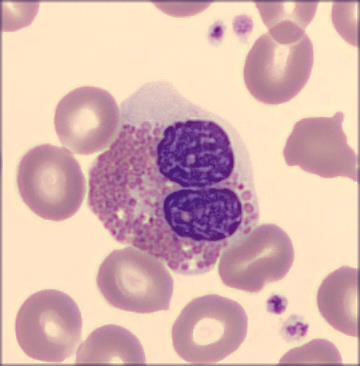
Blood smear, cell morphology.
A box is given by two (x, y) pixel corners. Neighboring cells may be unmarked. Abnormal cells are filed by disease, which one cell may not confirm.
Eosinophil: (87, 82)-(257, 279)